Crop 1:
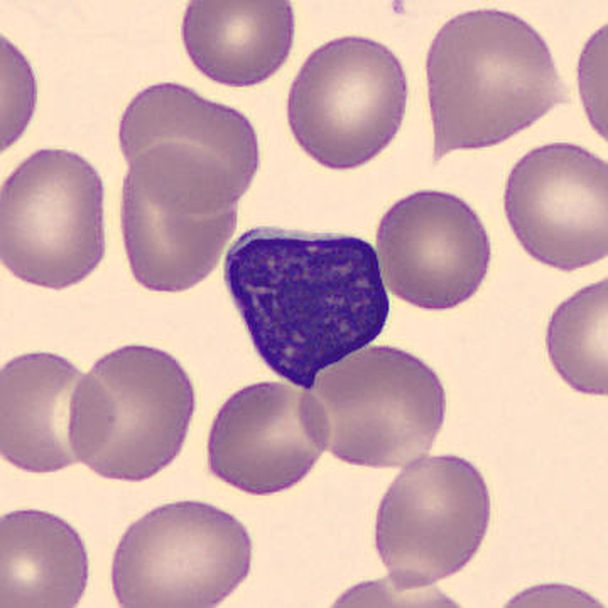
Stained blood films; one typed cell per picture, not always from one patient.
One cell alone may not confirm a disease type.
Chronic lymphocytic leukemia cell.
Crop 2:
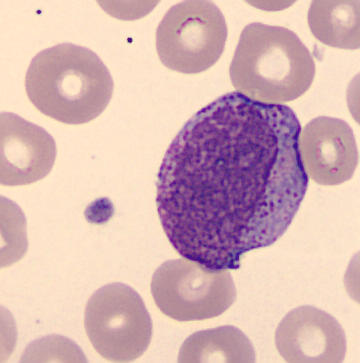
Promyelocyte.
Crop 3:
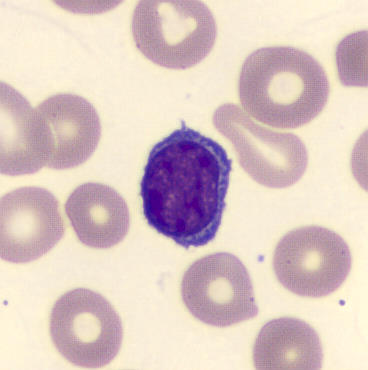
Lymphocyte.
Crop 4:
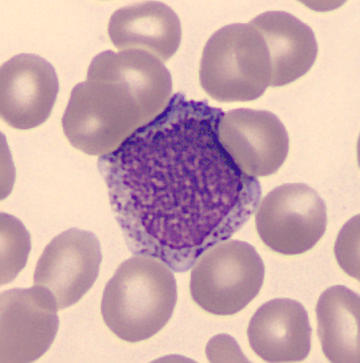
Myelocyte.
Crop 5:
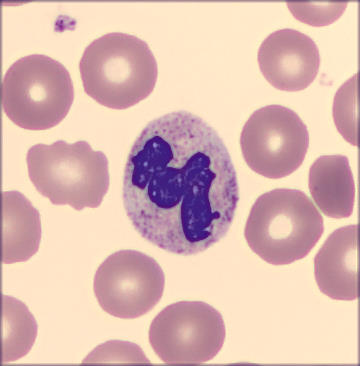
Neutrophil.
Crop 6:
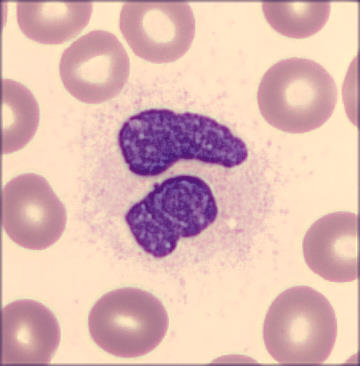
Lysed cell.